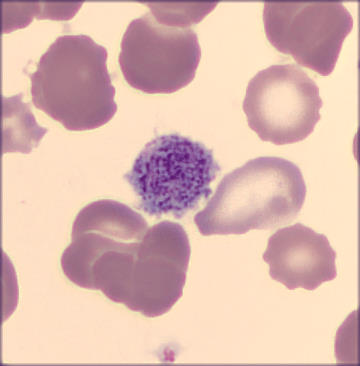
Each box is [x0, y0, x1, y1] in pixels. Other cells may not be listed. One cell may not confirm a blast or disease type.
Peripheral blood smear.
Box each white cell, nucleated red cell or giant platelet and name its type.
Giant platelet: [124, 132, 220, 218]